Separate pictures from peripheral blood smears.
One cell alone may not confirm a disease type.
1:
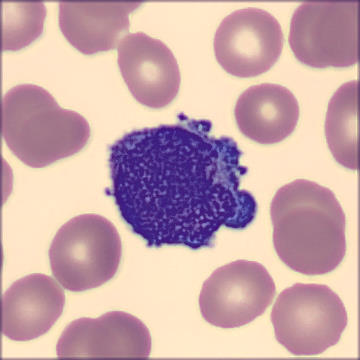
Acute promyelocytic leukemia (AML-M3) cell.
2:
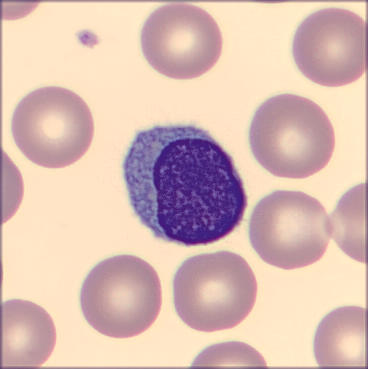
Lymphocyte.
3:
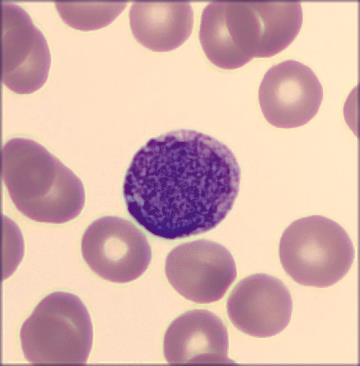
Undifferentiated blast.
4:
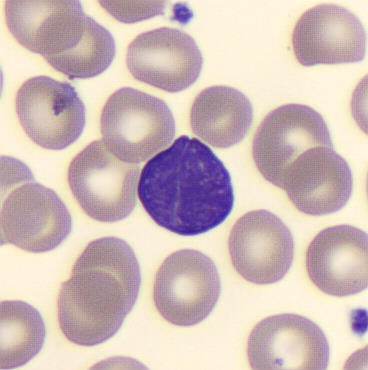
Follicular lymphoma cell.
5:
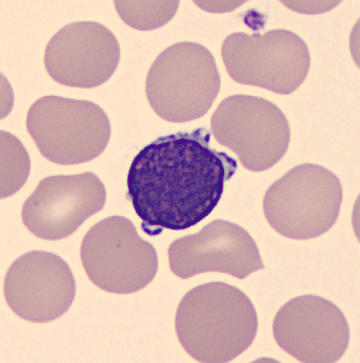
Lymphoblast.
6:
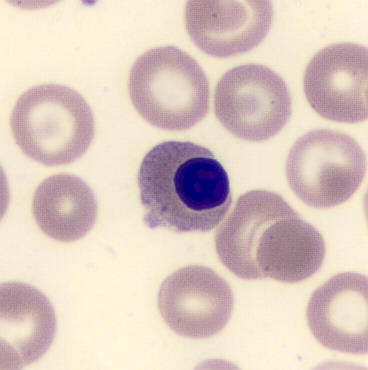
Erythroblast.